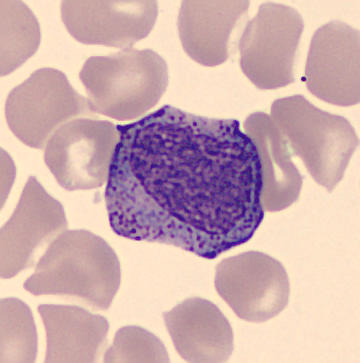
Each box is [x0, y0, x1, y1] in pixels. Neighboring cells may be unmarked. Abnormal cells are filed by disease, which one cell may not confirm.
Microscope photo of a blood film.
[103, 102, 267, 260]: myelocyte